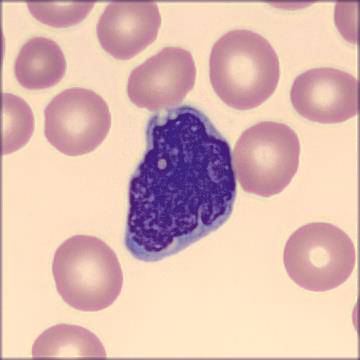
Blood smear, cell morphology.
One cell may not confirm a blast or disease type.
Undifferentiated blast.